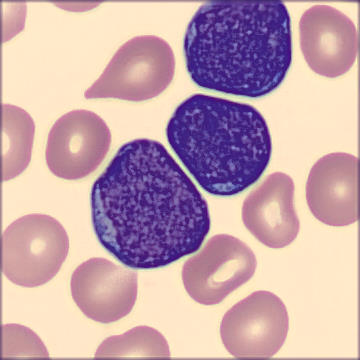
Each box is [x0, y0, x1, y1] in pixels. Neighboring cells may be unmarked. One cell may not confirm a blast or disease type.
Blood smear, cell morphology.
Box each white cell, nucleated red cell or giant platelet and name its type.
3 cells are marked: undifferentiated blast (3).
Undifferentiated blast: [88, 136, 210, 270]
Undifferentiated blast: [164, 93, 273, 197]
Undifferentiated blast: [181, 0, 294, 99]